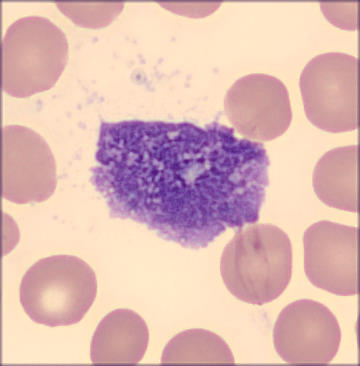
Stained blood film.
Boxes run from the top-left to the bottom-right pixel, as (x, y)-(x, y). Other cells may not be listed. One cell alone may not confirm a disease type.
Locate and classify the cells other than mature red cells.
Lysed cell: (89, 113)-(268, 251)